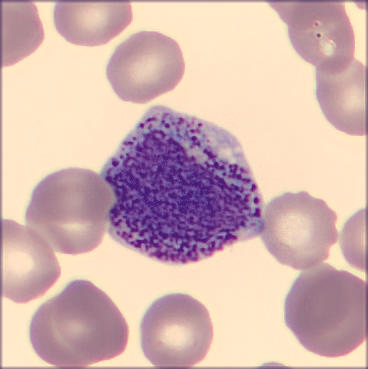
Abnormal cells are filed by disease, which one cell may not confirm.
Stained blood film.
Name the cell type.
This is a myelocyte.